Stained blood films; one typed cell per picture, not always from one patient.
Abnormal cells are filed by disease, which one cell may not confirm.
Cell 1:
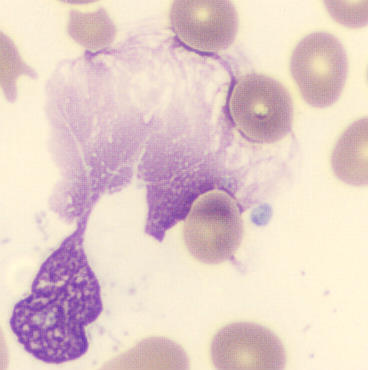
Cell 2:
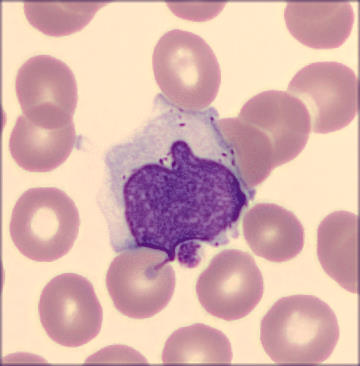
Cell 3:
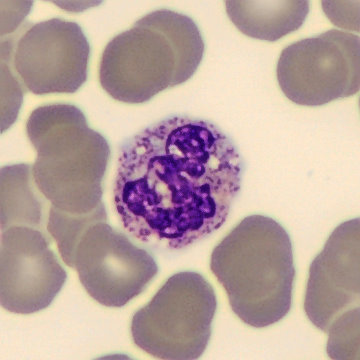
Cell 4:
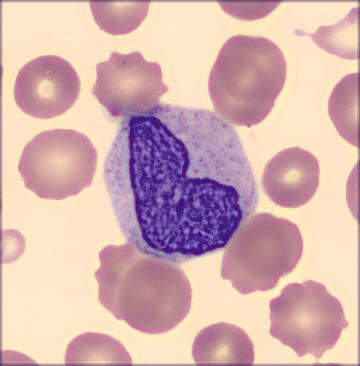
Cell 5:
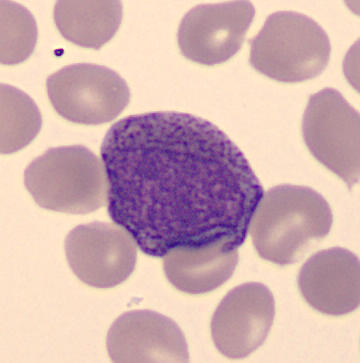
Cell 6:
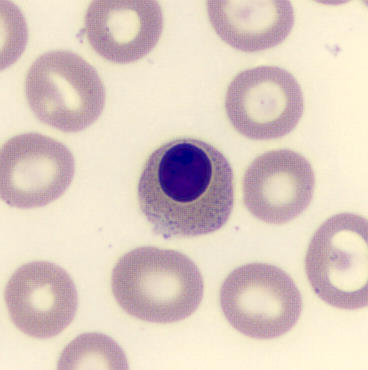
Cell 1: lysed cell
Cell 2: large granular lymphocyte
Cell 3: neutrophil
Cell 4: metamyelocyte
Cell 5: myelocyte
Cell 6: erythroblast